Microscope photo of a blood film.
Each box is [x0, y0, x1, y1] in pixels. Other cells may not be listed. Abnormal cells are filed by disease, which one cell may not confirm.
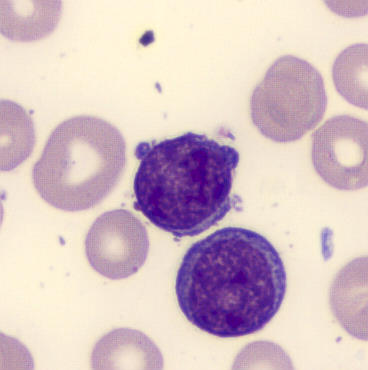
Lymphoblast: [130, 125, 242, 237]
Lymphoblast: [173, 226, 289, 340]